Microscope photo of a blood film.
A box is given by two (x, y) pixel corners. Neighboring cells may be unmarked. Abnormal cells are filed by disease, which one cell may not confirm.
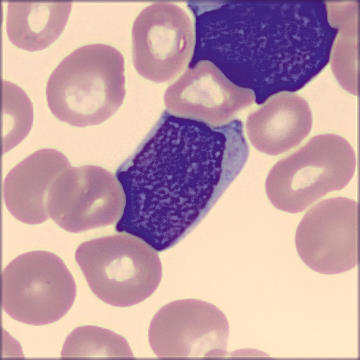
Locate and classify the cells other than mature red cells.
Undifferentiated blast: (113, 105)-(251, 253)
Undifferentiated blast: (167, 7)-(330, 109)